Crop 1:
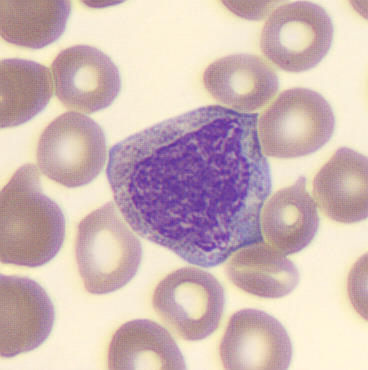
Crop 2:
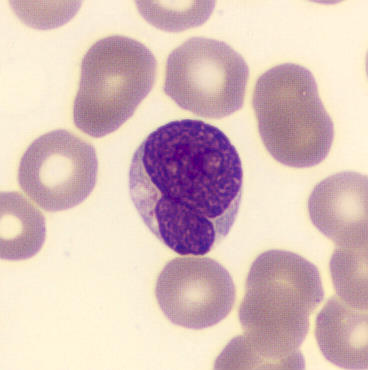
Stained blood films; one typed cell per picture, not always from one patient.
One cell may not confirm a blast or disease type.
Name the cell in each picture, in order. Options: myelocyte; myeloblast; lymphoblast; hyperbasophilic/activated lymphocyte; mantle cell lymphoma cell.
Crop 1: myelocyte
Crop 2: myeloblast